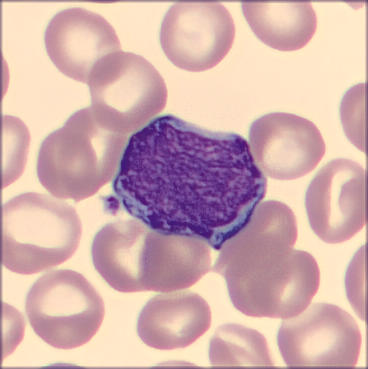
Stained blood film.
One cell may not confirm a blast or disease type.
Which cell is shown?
The cell is a lymphoblast.